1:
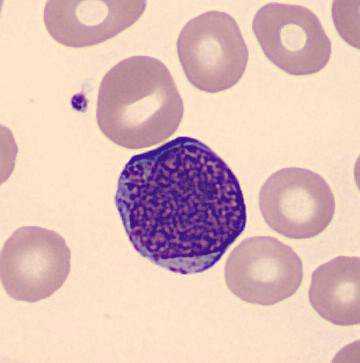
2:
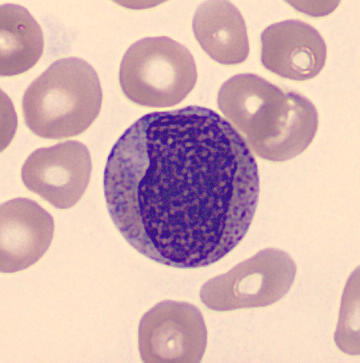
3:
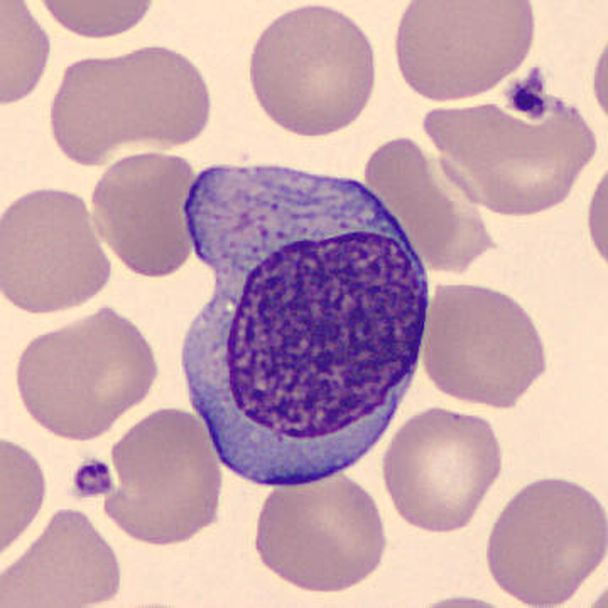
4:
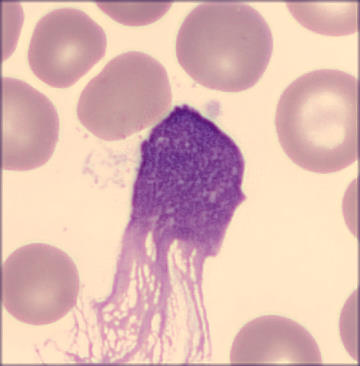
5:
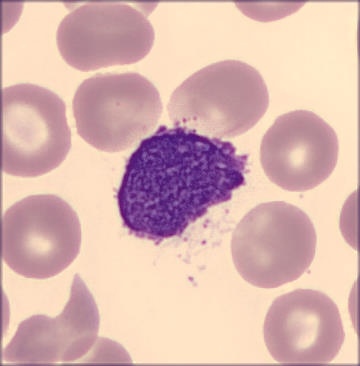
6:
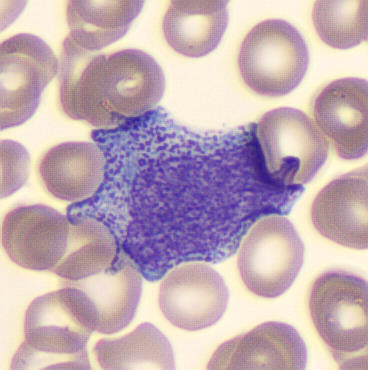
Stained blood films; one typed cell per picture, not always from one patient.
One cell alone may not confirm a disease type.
1: large granular lymphocyte
2: myelocyte
3: marginal zone lymphoma cell
4: lysed cell
5: lysed cell
6: promyelocyte